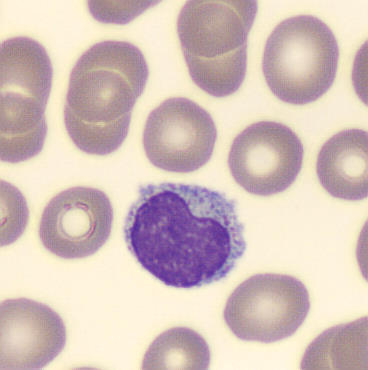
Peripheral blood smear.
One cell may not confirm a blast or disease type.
Large granular lymphocyte.